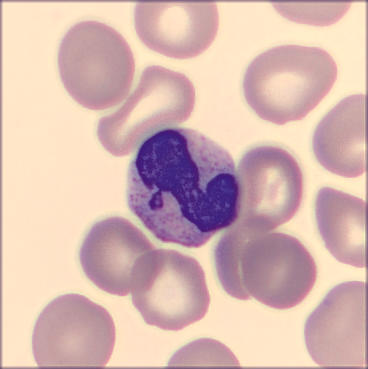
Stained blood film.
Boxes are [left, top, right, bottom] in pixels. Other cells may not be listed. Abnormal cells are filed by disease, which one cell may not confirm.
Neutrophil: [125, 126, 241, 248]